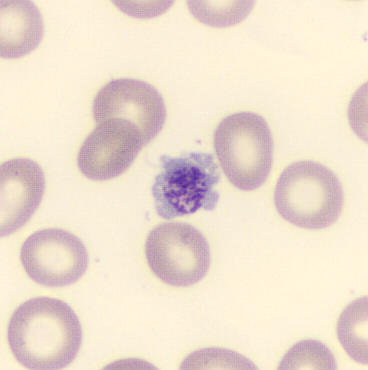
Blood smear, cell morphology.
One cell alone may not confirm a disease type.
This is a giant platelet.